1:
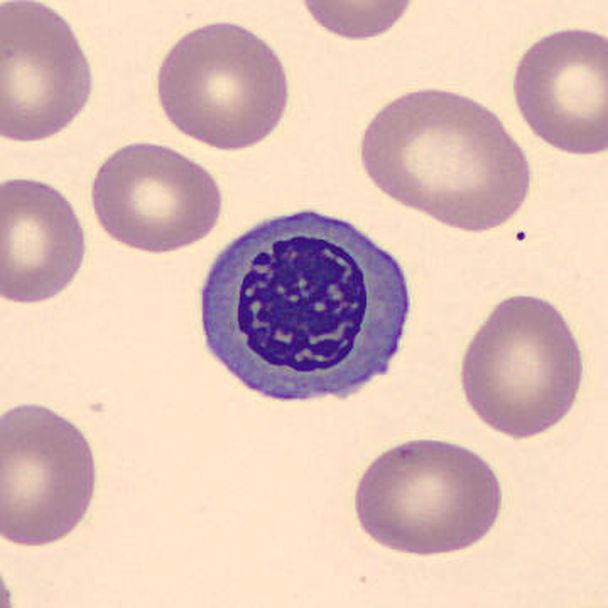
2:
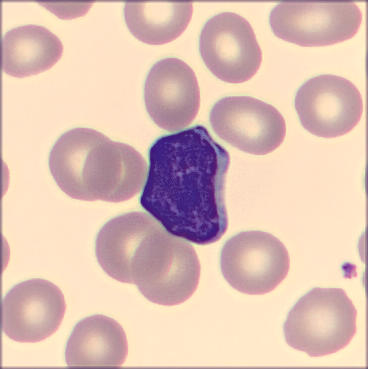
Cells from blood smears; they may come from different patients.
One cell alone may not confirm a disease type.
1: erythroblast
2: chronic lymphocytic leukemia cell